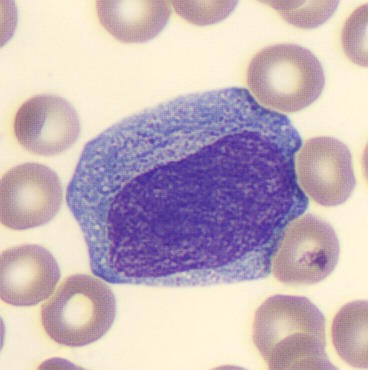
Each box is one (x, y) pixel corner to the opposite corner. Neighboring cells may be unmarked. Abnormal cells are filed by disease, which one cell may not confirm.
Stained blood film.
(68, 82) to (310, 293): monoblast